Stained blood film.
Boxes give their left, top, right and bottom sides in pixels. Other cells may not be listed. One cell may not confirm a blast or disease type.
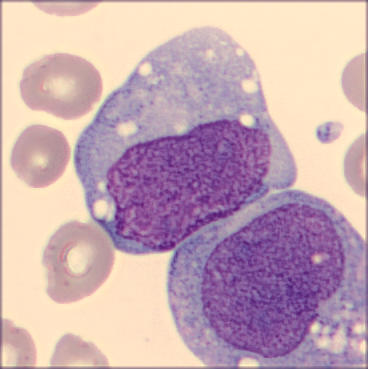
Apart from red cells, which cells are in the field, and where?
Monoblast: left=74, top=24, right=293, bottom=258
Monoblast: left=165, top=190, right=362, bottom=367